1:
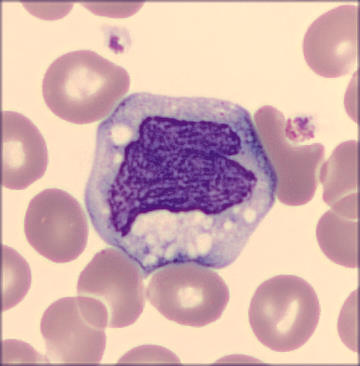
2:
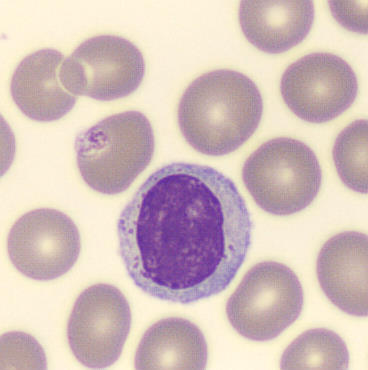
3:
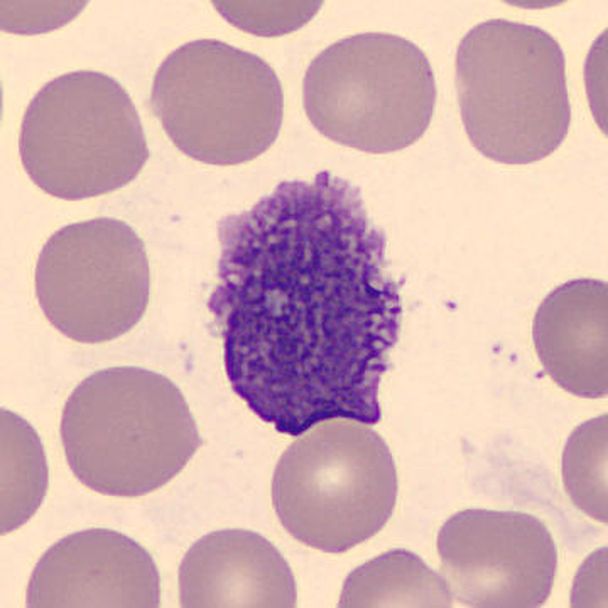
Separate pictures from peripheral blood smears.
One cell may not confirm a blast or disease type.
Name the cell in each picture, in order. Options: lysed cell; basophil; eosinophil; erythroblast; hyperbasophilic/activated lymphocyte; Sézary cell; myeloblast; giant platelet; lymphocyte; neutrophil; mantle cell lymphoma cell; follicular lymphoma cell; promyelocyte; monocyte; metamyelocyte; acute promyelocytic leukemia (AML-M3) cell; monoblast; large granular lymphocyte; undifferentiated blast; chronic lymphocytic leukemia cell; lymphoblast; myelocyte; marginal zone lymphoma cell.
1: monocyte
2: large granular lymphocyte
3: lysed cell